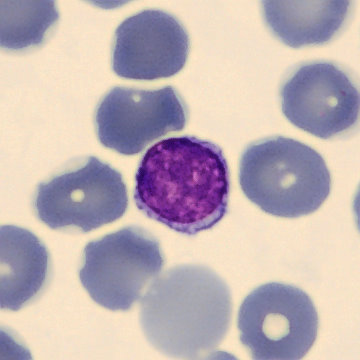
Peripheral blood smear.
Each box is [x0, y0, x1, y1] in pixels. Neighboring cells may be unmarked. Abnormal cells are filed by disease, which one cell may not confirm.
Chronic lymphocytic leukemia cell: [55, 0, 165, 9]
Chronic lymphocytic leukemia cell: [133, 133, 232, 236]